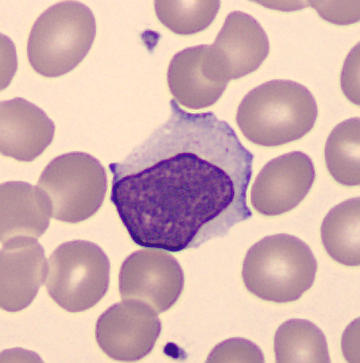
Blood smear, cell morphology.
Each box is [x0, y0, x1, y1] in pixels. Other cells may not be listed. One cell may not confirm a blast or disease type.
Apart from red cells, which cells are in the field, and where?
Hyperbasophilic/activated lymphocyte: [110, 103, 253, 254]